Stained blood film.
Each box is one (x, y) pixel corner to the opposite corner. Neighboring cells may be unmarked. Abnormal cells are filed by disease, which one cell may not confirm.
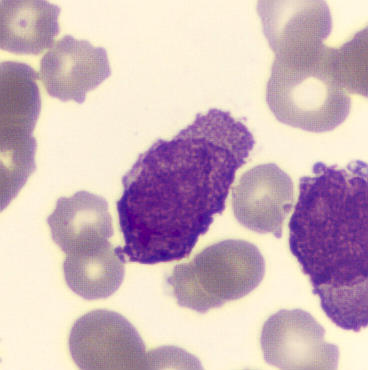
Acute promyelocytic leukemia (AML-M3) cell: (114, 108) to (256, 267)
Acute promyelocytic leukemia (AML-M3) cell: (280, 135) to (368, 332)